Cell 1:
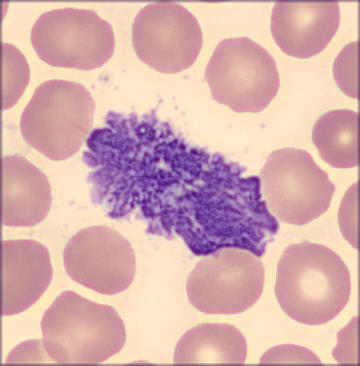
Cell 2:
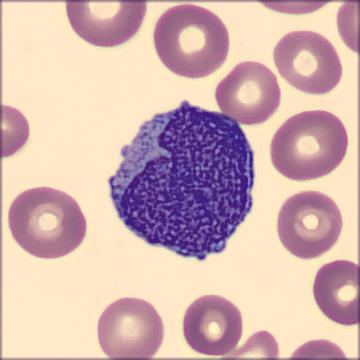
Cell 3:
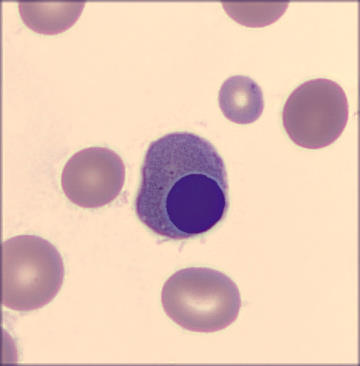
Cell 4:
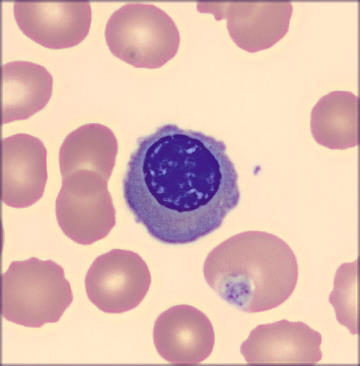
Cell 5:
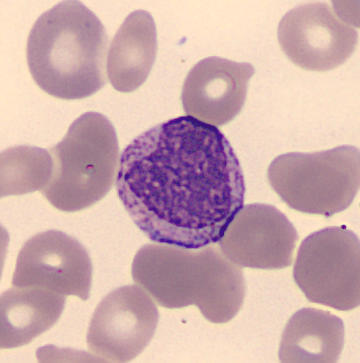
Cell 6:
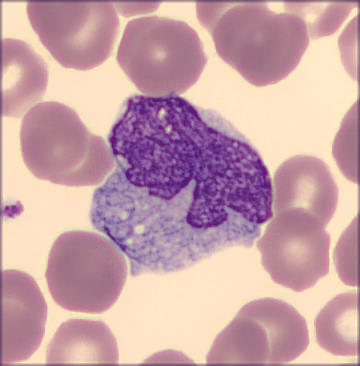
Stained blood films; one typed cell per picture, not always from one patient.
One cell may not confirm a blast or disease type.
Cell 1: lysed cell
Cell 2: acute promyelocytic leukemia (AML-M3) cell
Cell 3: erythroblast
Cell 4: erythroblast
Cell 5: myelocyte
Cell 6: monocyte